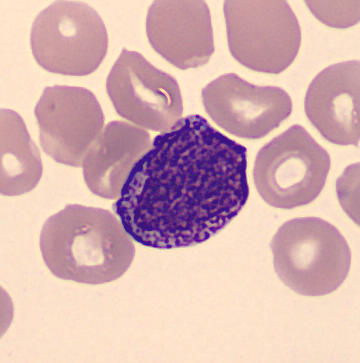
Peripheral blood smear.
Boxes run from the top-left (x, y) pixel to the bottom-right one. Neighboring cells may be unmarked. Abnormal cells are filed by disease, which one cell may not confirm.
Promyelocyte: (115, 114) to (251, 252)